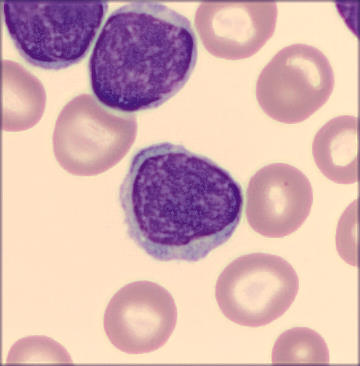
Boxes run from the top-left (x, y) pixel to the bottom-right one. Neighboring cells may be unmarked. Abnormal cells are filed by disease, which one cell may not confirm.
Stained blood film.
Chronic lymphocytic leukemia cell: (4, 0) to (94, 72)
Chronic lymphocytic leukemia cell: (87, 1) to (199, 112)
Chronic lymphocytic leukemia cell: (120, 139) to (243, 264)
Chronic lymphocytic leukemia cell: (329, 0) to (360, 47)
4 cells are marked: chronic lymphocytic leukemia cell (4).